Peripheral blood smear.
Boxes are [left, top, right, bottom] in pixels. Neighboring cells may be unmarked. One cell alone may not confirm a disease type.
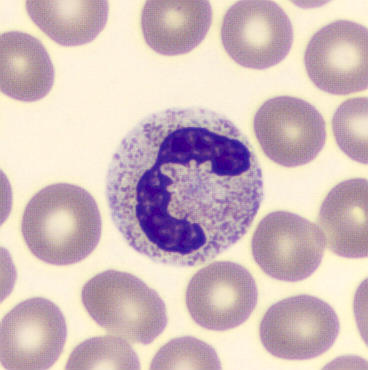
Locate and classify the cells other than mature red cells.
Neutrophil: [104, 104, 265, 269]